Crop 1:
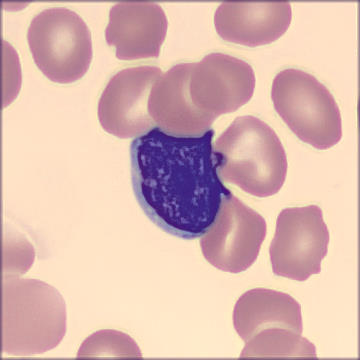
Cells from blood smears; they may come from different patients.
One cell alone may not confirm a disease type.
Chronic lymphocytic leukemia cell.
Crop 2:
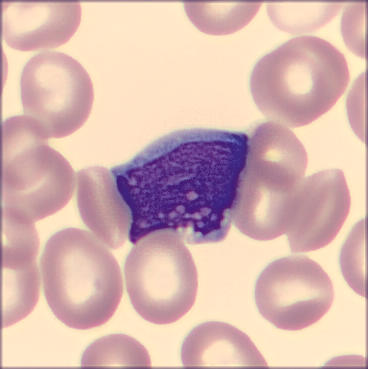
Lymphoblast.
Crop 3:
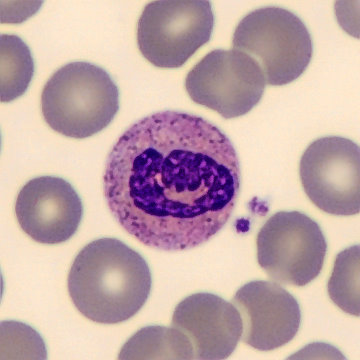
Neutrophil.
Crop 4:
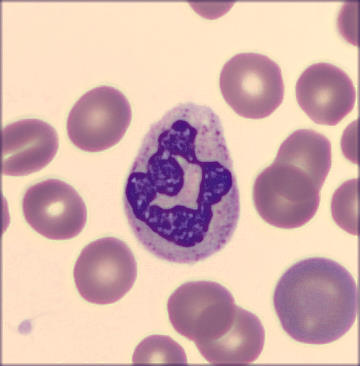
Neutrophil.